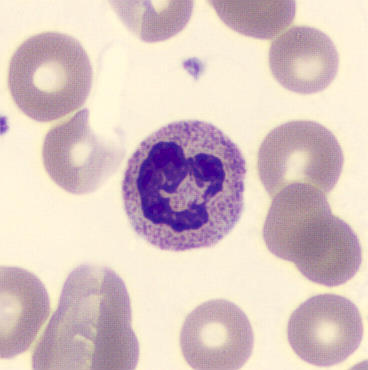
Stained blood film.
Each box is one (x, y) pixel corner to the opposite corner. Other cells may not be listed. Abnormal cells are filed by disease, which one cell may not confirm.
(121, 118) to (250, 254): neutrophil